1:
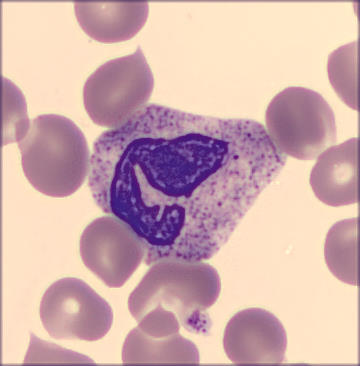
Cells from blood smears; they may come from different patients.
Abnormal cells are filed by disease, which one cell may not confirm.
Neutrophil.
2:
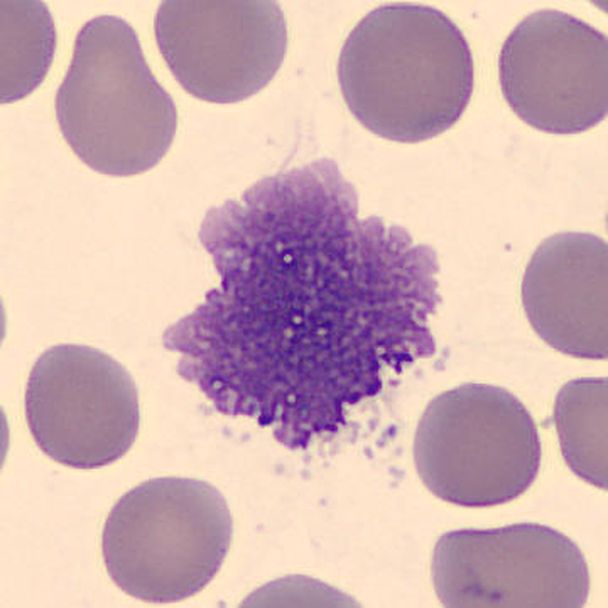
Lysed cell.
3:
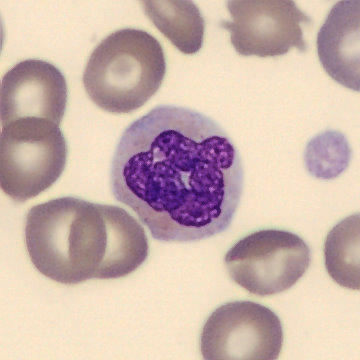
Neutrophil.